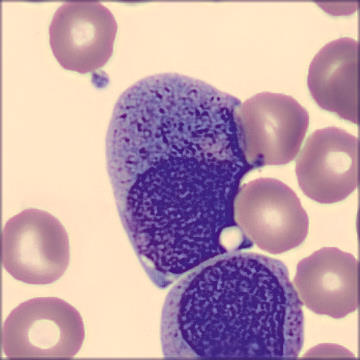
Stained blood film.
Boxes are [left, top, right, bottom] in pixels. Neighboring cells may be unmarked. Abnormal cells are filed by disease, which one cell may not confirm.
Acute promyelocytic leukemia (AML-M3) cell: [103, 68, 252, 289]
Acute promyelocytic leukemia (AML-M3) cell: [137, 258, 291, 360]